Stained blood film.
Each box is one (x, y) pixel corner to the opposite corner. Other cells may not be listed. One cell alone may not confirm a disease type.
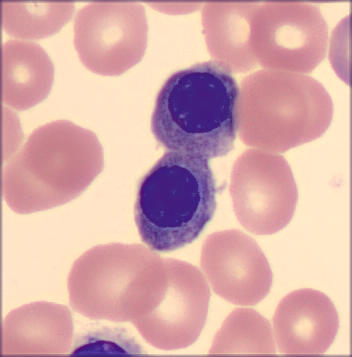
Erythroblast: (132, 148) to (217, 250)
Erythroblast: (151, 59) to (240, 161)